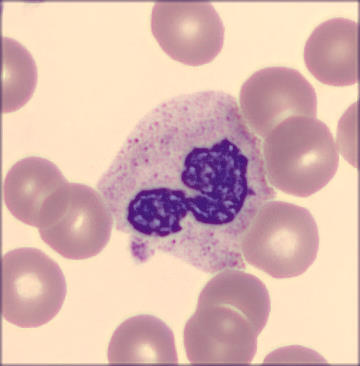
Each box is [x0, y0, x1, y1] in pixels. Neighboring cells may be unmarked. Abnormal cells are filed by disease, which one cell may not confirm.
Microscope photo of a blood film.
Neutrophil: [97, 88, 270, 277]